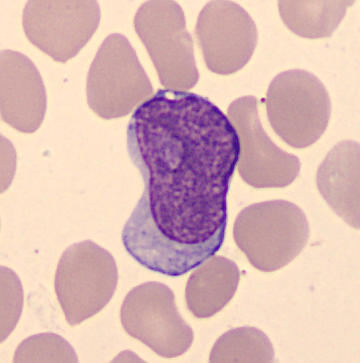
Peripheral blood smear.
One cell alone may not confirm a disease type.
Mantle cell lymphoma cell.